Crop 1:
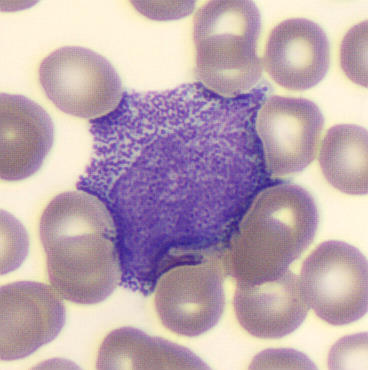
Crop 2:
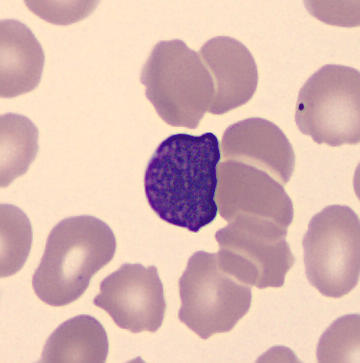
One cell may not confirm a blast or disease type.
Stained blood films; one typed cell per picture, not always from one patient.
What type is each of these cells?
Crop 1: promyelocyte
Crop 2: follicular lymphoma cell